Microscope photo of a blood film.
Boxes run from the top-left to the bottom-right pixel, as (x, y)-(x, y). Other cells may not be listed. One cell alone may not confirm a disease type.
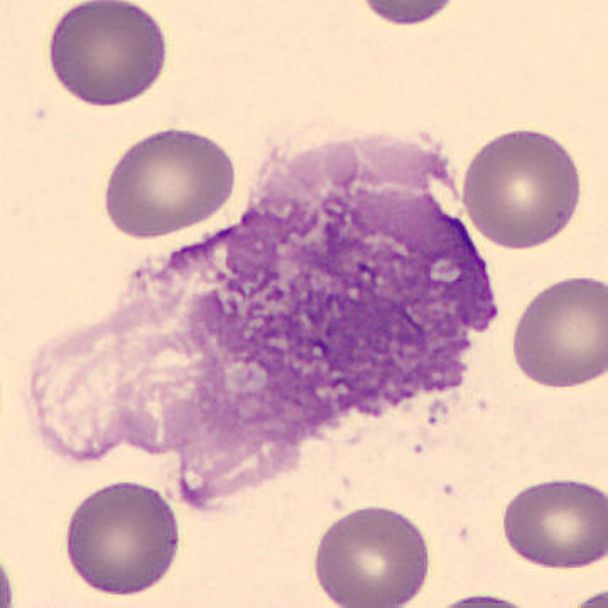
Lysed cell: (46, 140)-(510, 510)